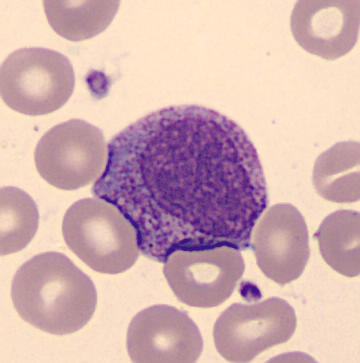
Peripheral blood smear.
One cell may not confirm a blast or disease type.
Classified as a promyelocyte.